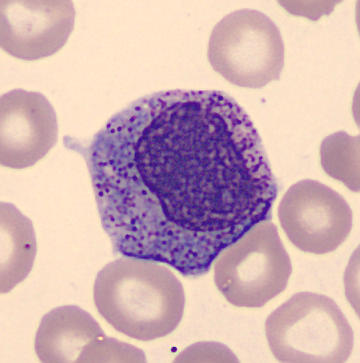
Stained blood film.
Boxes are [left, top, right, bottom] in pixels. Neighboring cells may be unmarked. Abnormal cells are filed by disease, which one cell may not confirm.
Promyelocyte: [86, 84, 277, 278]